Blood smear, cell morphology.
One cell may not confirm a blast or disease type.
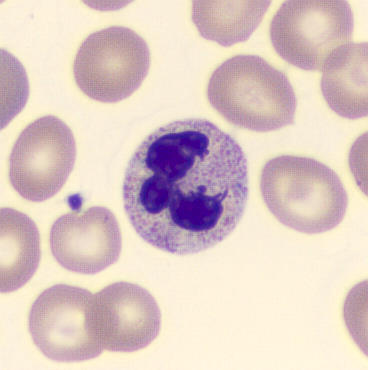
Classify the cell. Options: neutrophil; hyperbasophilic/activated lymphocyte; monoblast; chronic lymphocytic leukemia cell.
Neutrophil.